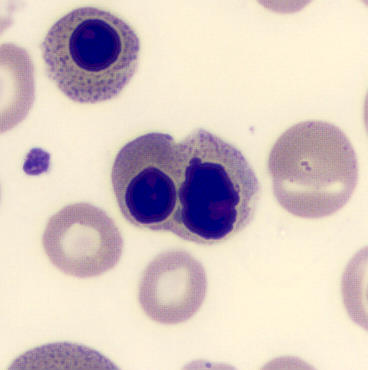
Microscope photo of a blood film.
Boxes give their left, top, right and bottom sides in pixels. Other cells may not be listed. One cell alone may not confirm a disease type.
3 cells are marked: erythroblast (3).
Erythroblast: left=42, top=4, right=140, bottom=104
Erythroblast: left=108, top=130, right=182, bottom=228
Erythroblast: left=173, top=130, right=277, bottom=231